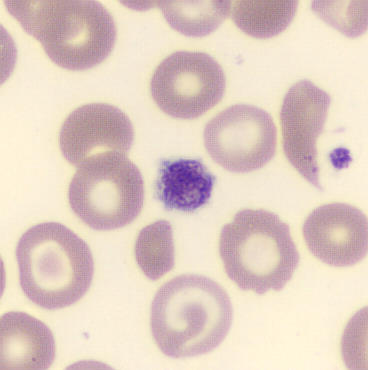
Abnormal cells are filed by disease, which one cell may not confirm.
Microscope photo of a blood film.
Classified as a giant platelet.